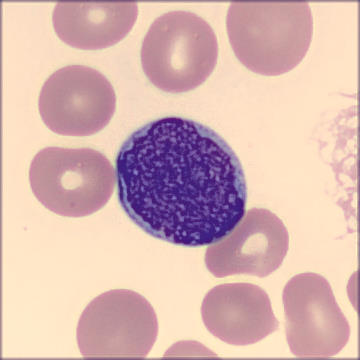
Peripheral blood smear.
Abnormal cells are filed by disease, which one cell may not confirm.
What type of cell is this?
Undifferentiated blast.